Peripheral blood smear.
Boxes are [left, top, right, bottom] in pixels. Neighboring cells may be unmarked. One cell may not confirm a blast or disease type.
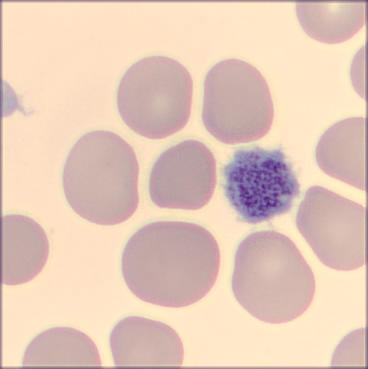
[221, 145, 298, 223]: giant platelet